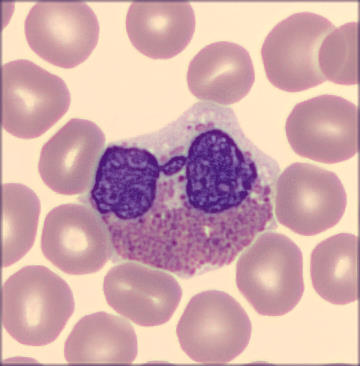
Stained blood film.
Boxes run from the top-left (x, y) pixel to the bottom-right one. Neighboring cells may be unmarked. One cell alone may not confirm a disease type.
Eosinophil: (86, 100) to (277, 278)